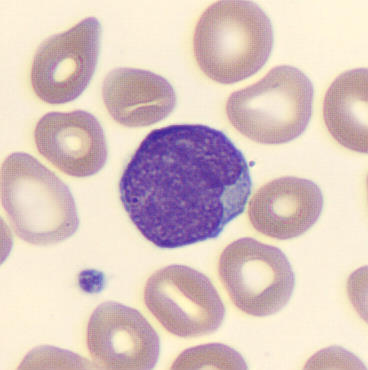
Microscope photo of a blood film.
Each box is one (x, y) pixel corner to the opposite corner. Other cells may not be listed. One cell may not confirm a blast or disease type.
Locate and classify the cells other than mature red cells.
Mantle cell lymphoma cell: (116, 120) to (256, 251)